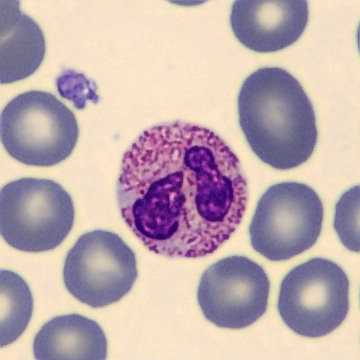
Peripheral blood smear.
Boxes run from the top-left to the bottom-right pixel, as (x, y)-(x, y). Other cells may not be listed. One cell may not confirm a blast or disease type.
Neutrophil: (112, 117)-(250, 262)